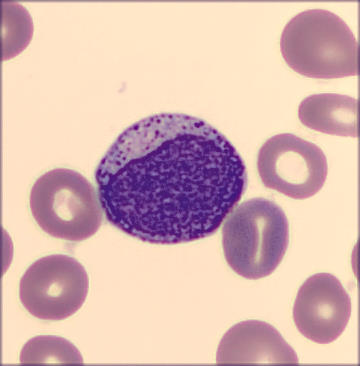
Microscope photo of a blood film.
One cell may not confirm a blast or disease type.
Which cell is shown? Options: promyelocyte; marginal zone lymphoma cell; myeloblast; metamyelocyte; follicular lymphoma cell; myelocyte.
The cell is a myelocyte.